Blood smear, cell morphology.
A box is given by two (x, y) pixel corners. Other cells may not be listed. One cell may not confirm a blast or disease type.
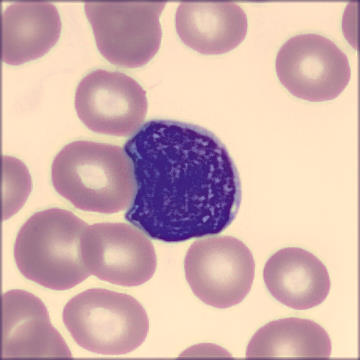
Undifferentiated blast: (121, 116)-(242, 243)